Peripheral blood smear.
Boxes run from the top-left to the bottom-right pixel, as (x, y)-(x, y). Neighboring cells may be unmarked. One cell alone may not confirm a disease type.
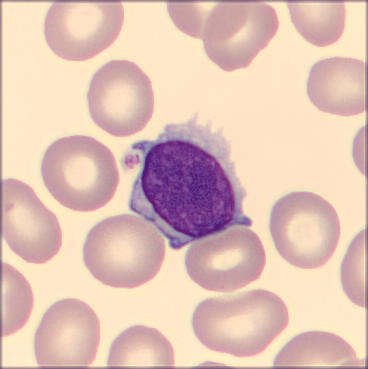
(126, 119)-(246, 248): lymphocyte